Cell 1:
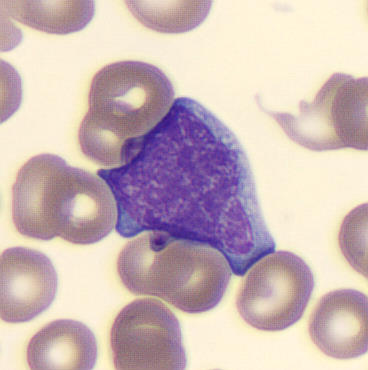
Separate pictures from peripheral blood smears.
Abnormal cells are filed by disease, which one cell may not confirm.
Myeloblast.
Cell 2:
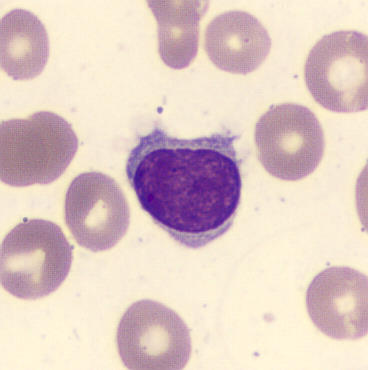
Lymphocyte.
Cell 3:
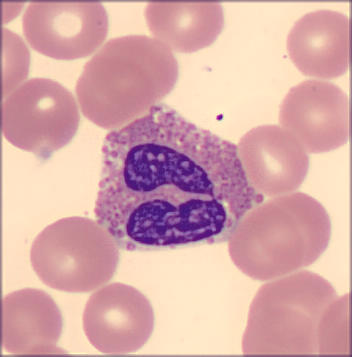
Eosinophil.
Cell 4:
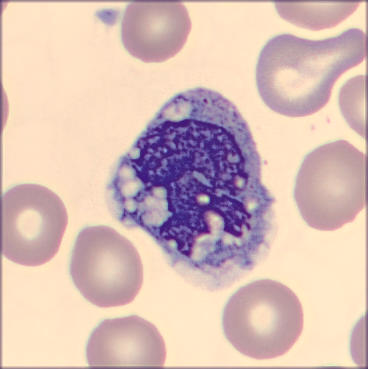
Monocyte.